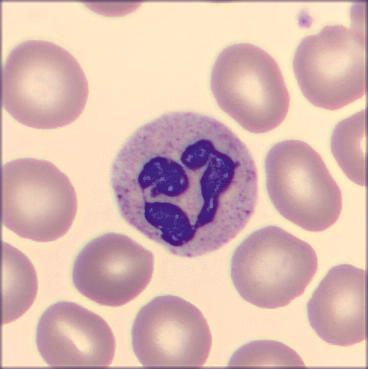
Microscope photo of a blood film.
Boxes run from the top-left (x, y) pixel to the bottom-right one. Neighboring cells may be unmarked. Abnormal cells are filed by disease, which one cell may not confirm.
(109, 108) to (258, 258): neutrophil